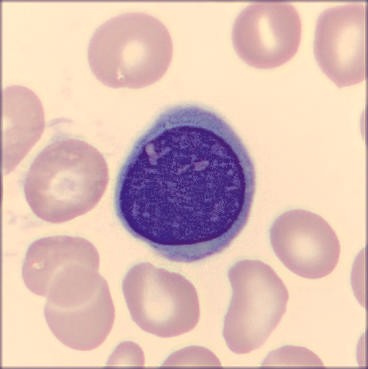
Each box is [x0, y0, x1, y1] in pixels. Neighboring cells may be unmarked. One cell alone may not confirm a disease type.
Blood smear, cell morphology.
Sézary cell: [113, 102, 257, 264]